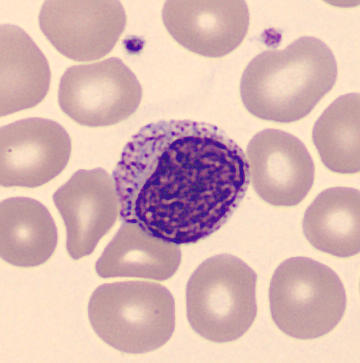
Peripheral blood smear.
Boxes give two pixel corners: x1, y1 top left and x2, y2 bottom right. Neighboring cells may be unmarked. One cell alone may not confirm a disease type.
x1=112 y1=114 x2=250 y2=246: myelocyte